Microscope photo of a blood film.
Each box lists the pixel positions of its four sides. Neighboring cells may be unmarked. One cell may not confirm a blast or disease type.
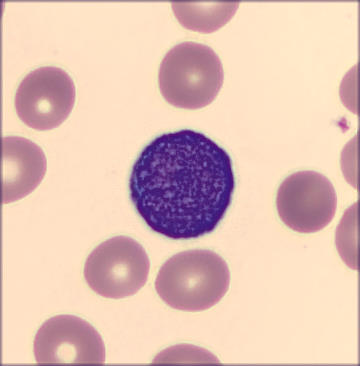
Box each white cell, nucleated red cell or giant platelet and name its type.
Lymphoblast: left=126, top=125, right=237, bottom=240